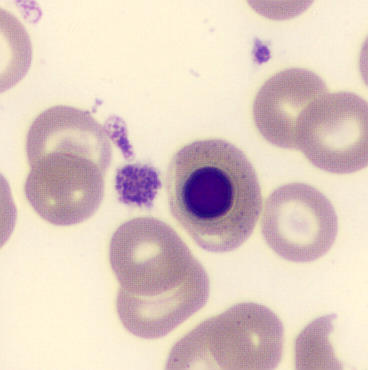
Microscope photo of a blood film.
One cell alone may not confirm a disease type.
Erythroblast.